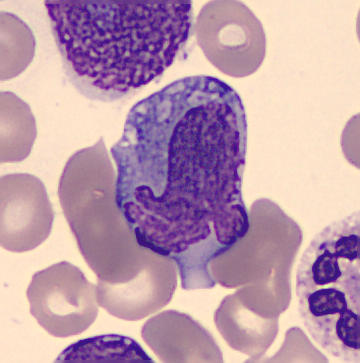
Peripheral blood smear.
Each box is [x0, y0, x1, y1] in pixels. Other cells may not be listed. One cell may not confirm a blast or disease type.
Myeloblast: [110, 69, 252, 286]
Neutrophil: [293, 209, 360, 362]